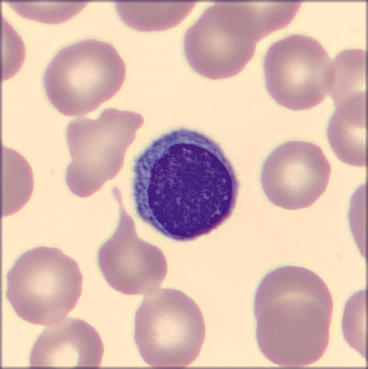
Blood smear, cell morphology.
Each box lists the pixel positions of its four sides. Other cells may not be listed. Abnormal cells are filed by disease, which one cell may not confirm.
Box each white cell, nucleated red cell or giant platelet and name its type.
Lymphocyte: left=130, top=125, right=239, bottom=241